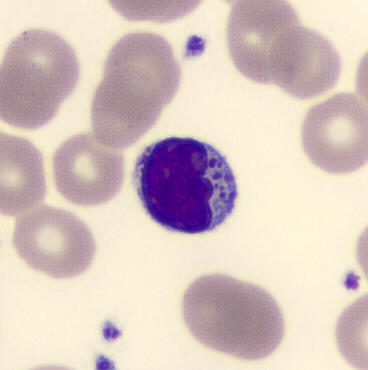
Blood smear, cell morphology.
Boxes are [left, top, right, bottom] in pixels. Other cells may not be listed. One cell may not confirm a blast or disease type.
[132, 132, 241, 236]: large granular lymphocyte